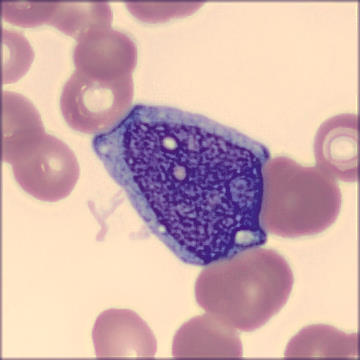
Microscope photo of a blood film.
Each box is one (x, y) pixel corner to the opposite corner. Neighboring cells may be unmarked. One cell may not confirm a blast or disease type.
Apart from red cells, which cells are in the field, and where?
Undifferentiated blast: (92, 100) to (272, 267)